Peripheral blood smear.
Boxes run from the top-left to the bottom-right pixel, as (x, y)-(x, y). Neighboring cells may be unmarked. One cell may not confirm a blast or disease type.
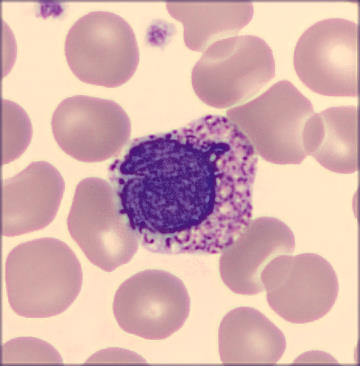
Basophil: (113, 113)-(257, 257)